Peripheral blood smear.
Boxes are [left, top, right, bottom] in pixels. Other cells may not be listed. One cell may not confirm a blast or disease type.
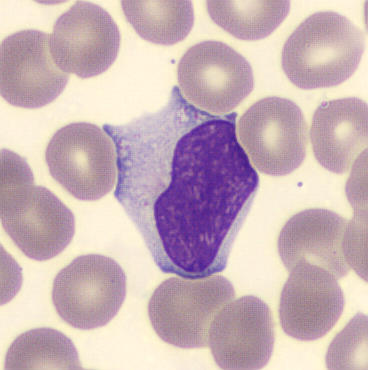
Hyperbasophilic/activated lymphocyte: [111, 90, 260, 281]